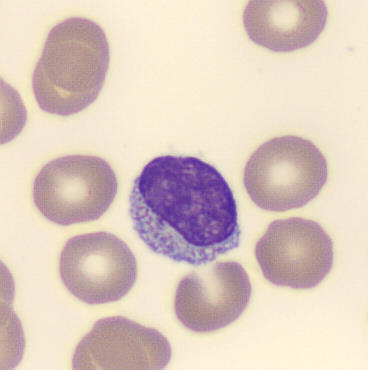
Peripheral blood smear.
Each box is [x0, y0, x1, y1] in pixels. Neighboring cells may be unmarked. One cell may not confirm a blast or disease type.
[126, 150, 242, 267]: large granular lymphocyte